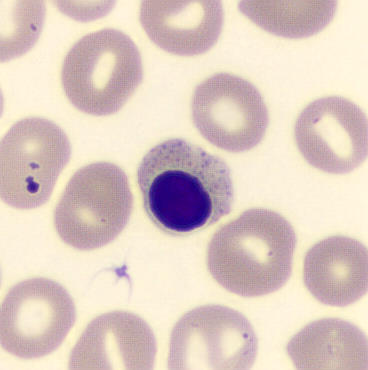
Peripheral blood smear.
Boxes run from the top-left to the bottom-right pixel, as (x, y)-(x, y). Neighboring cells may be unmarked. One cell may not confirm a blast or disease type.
(136, 136)-(233, 235): erythroblast